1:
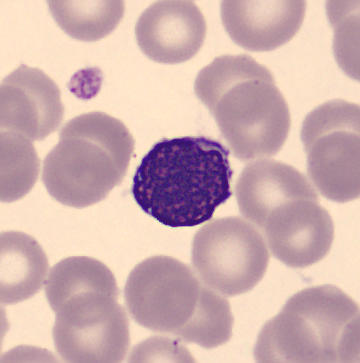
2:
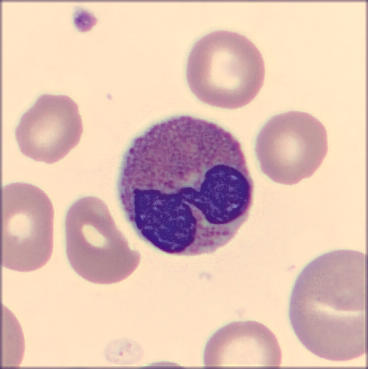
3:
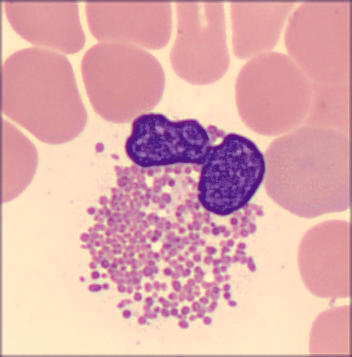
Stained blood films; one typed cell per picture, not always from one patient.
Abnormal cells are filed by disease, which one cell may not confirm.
1: lymphocyte
2: eosinophil
3: eosinophil